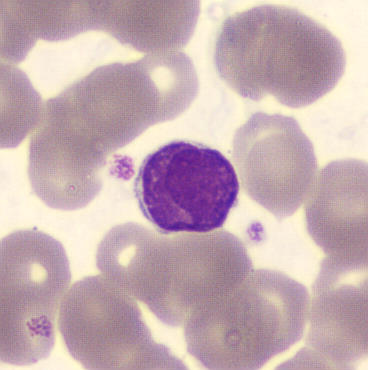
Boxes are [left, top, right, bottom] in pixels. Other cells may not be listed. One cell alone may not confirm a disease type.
Peripheral blood smear.
[135, 136, 240, 234]: Sézary cell